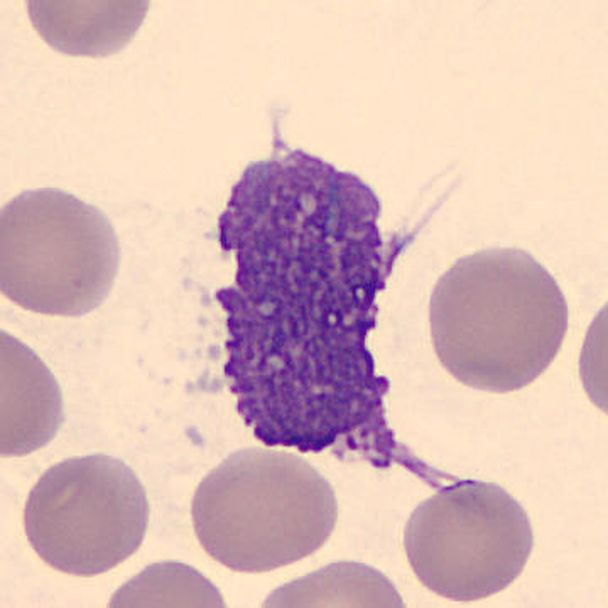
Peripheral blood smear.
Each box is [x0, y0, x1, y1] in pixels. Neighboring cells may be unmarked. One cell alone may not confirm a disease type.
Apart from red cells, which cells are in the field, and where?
Lysed cell: [215, 141, 400, 469]